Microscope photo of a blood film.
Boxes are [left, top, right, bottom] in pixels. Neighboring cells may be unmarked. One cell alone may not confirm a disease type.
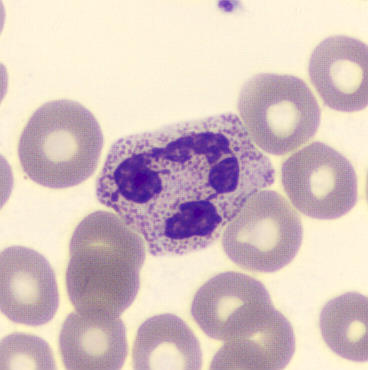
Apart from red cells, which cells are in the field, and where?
Neutrophil: [95, 108, 274, 258]